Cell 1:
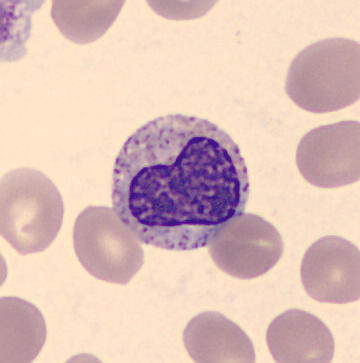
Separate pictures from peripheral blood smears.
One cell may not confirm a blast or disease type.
Metamyelocyte.
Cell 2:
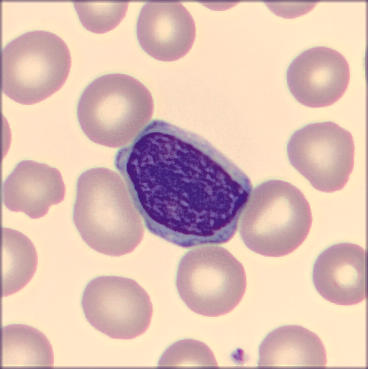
Chronic lymphocytic leukemia cell.
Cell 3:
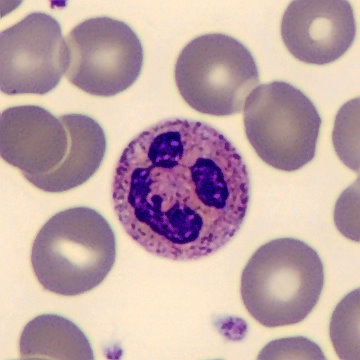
Neutrophil.
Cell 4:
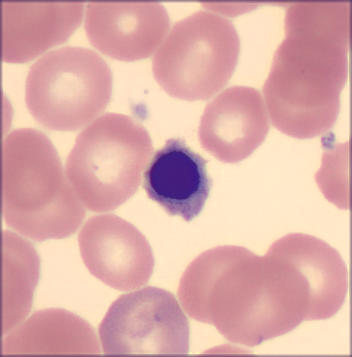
Erythroblast.